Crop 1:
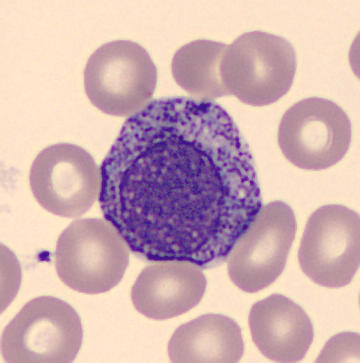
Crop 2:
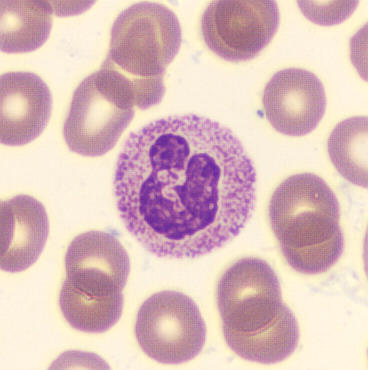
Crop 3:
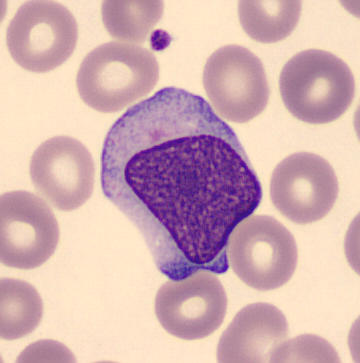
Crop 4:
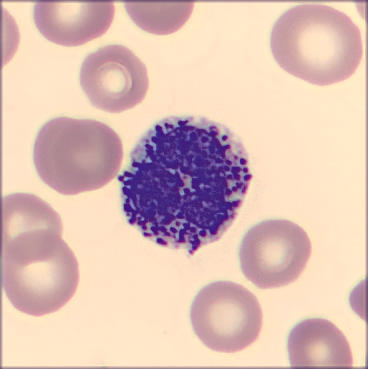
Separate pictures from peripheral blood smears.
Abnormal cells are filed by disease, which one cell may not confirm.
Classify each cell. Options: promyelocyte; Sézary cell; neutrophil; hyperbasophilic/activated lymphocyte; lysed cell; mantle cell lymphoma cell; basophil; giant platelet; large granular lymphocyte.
Crop 1: promyelocyte
Crop 2: neutrophil
Crop 3: hyperbasophilic/activated lymphocyte
Crop 4: basophil